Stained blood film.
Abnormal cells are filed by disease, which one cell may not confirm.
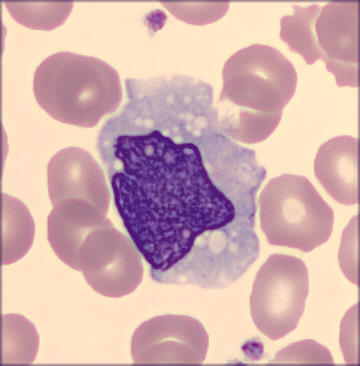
The cell is a monocyte.